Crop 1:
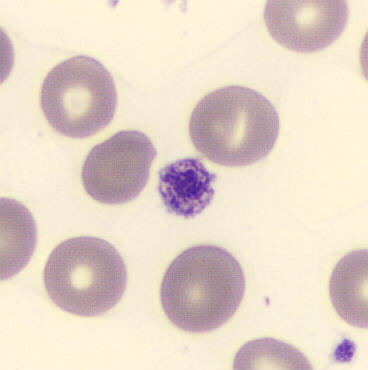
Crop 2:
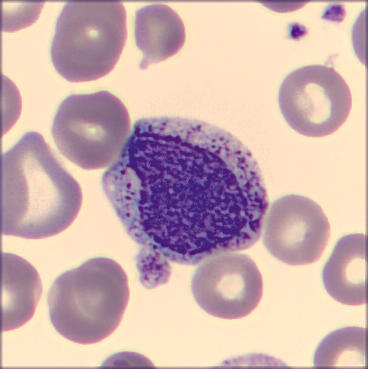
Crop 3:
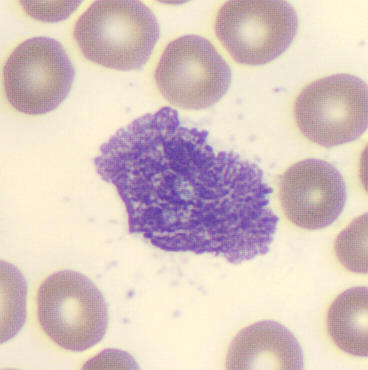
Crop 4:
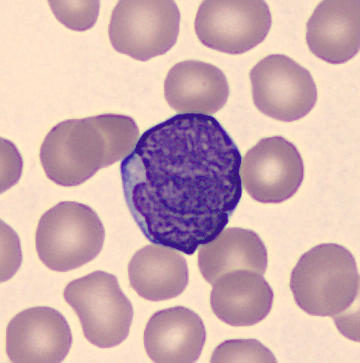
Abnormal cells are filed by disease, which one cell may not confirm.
Cells from blood smears; they may come from different patients.
Crop 1: giant platelet
Crop 2: myelocyte
Crop 3: lysed cell
Crop 4: lymphoblast